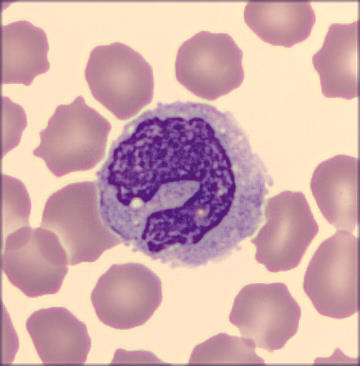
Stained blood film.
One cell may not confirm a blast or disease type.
The cell is a monocyte.